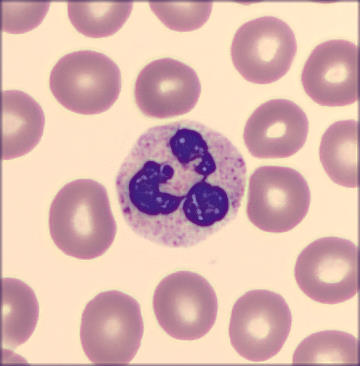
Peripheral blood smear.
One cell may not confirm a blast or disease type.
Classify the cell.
The cell is a neutrophil.